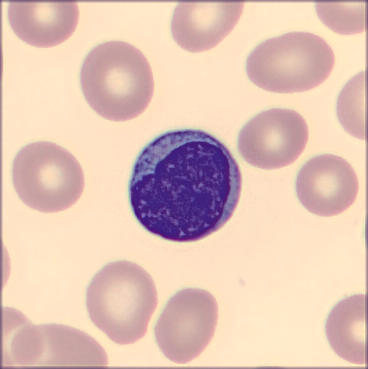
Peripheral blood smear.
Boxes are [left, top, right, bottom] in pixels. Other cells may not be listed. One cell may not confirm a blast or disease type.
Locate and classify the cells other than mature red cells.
Chronic lymphocytic leukemia cell: [127, 125, 242, 244]